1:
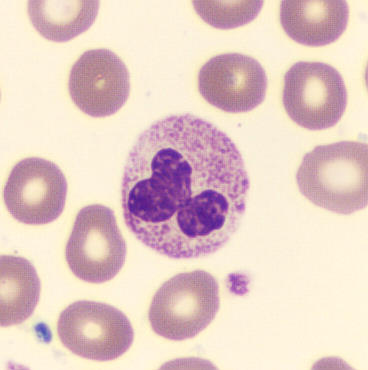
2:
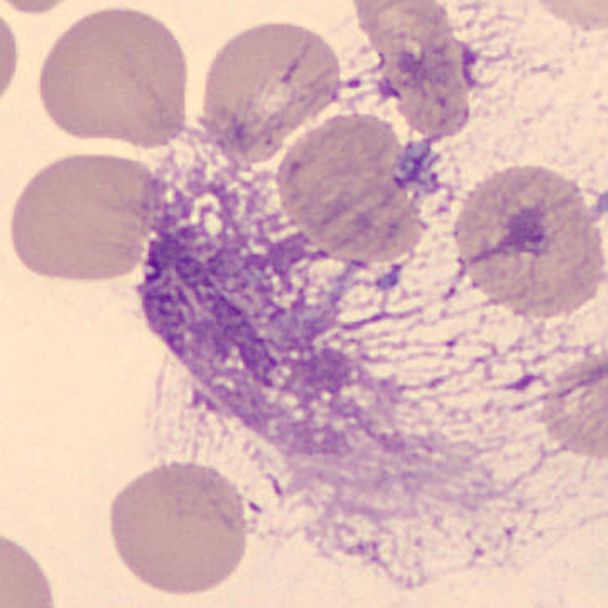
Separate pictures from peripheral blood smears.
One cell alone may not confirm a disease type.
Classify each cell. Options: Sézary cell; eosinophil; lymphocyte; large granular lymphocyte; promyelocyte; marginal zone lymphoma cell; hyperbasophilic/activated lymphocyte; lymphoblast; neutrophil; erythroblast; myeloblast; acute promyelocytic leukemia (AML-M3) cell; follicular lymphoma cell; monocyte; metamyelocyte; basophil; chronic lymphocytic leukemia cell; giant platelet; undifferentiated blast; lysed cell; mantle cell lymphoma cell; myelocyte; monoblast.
1: neutrophil
2: lysed cell